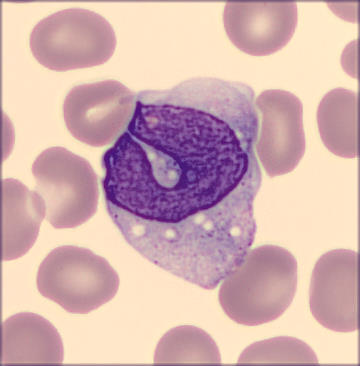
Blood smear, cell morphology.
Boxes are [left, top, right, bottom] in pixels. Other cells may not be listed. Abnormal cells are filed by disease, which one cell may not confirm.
[101, 77, 262, 292]: monocyte